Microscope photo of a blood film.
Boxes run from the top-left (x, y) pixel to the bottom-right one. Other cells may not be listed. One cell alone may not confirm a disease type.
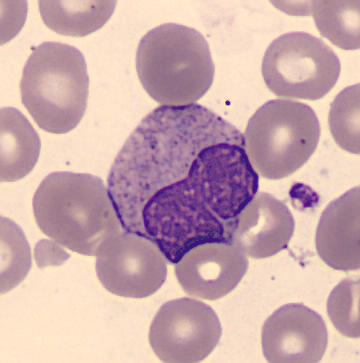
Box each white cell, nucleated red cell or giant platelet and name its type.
Metamyelocyte: (105, 103) to (259, 264)